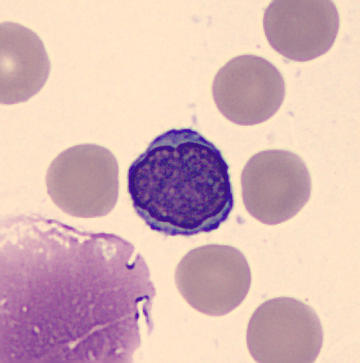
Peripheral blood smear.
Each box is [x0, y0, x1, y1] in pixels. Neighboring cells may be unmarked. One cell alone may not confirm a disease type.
[125, 126, 235, 238]: chronic lymphocytic leukemia cell